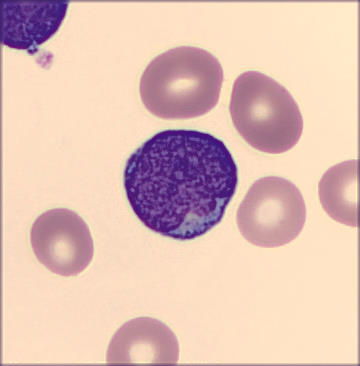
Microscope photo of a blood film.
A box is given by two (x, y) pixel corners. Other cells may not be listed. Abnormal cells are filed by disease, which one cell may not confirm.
(122, 127)-(238, 240): lymphoblast